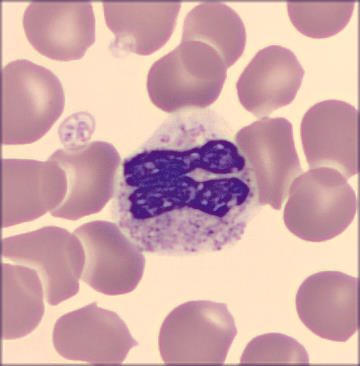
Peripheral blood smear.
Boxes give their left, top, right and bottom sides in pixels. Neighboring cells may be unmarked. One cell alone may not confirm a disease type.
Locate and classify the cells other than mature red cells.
Neutrophil: left=115, top=110, right=258, bottom=258